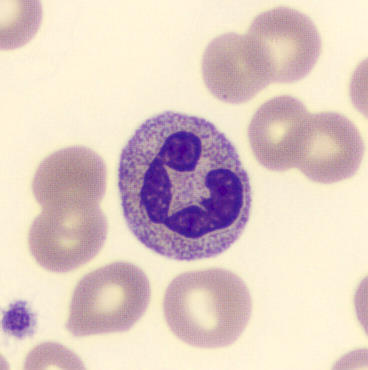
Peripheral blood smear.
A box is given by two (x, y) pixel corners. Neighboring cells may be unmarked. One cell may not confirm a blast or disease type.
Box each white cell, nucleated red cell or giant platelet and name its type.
Neutrophil: (114, 109)-(255, 263)